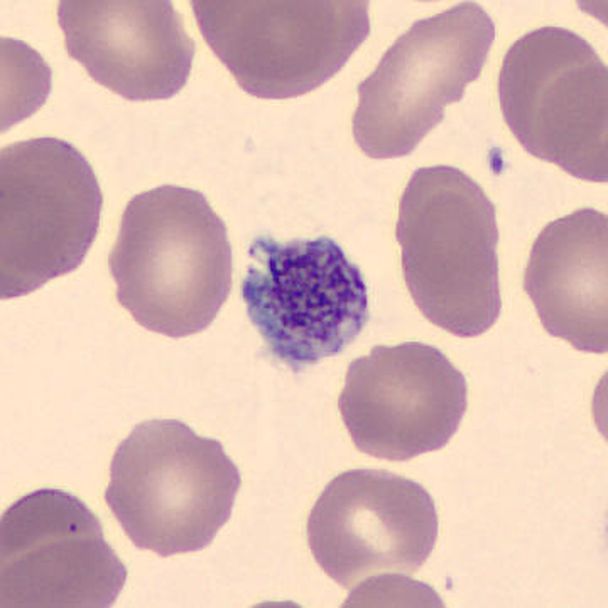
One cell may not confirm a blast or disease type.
Microscope photo of a blood film.
Classified as a giant platelet.